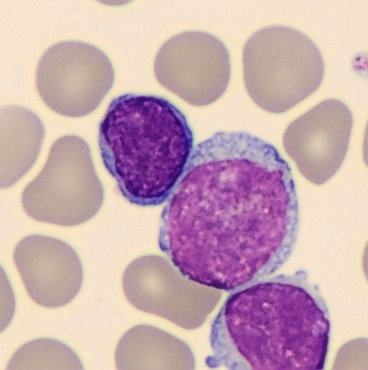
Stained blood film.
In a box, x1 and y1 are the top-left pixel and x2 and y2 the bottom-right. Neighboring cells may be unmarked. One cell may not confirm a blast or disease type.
3 cells are marked: chronic lymphocytic leukemia cell (3).
Chronic lymphocytic leukemia cell: x1=96 y1=90 x2=196 y2=207
Chronic lymphocytic leukemia cell: x1=158 y1=129 x2=300 y2=292
Chronic lymphocytic leukemia cell: x1=209 y1=271 x2=333 y2=370